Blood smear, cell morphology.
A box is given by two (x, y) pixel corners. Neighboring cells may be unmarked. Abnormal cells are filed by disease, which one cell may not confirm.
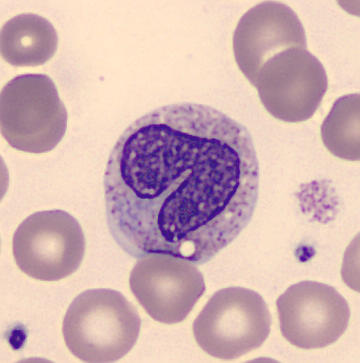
(101, 101)-(258, 265): metamyelocyte